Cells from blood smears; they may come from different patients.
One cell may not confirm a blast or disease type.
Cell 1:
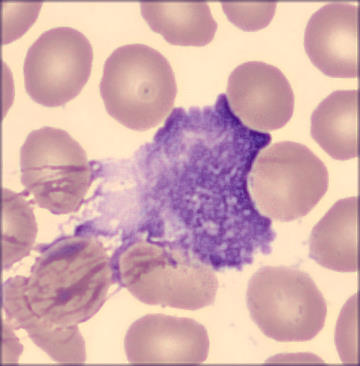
Lysed cell.
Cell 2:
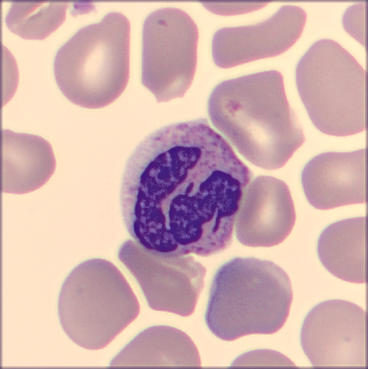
Neutrophil.